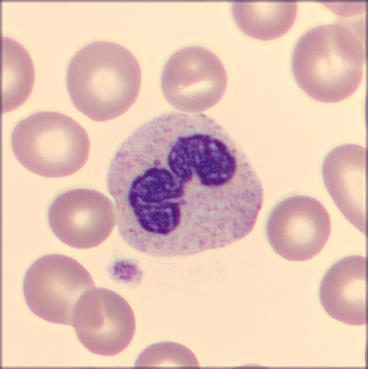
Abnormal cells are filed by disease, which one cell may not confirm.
Microscope photo of a blood film.
Classified as a neutrophil.